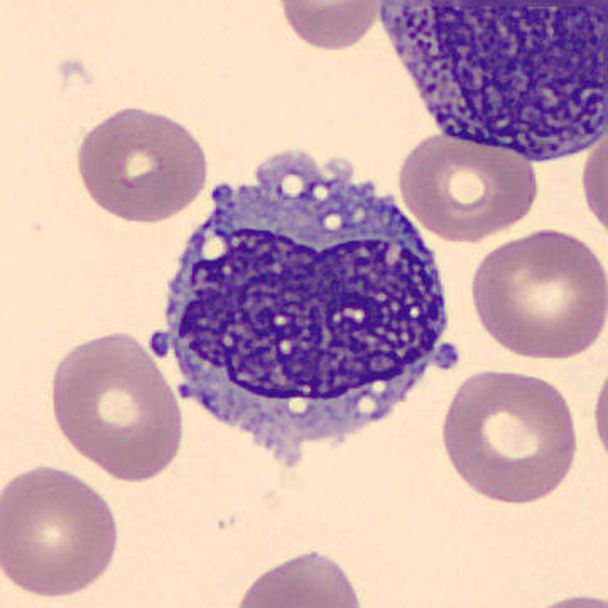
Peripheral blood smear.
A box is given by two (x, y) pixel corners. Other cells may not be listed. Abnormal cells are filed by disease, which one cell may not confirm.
(161, 150)-(454, 464): monoblast